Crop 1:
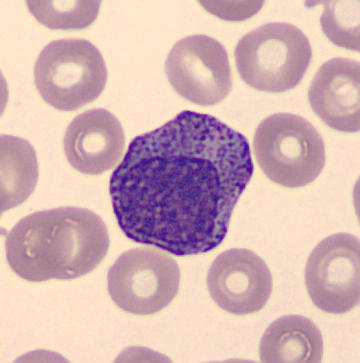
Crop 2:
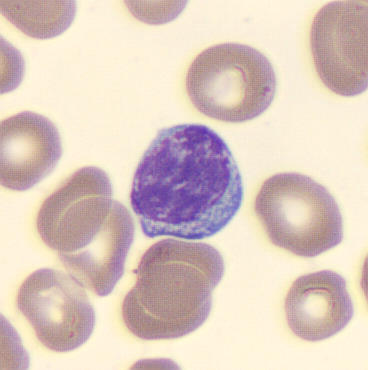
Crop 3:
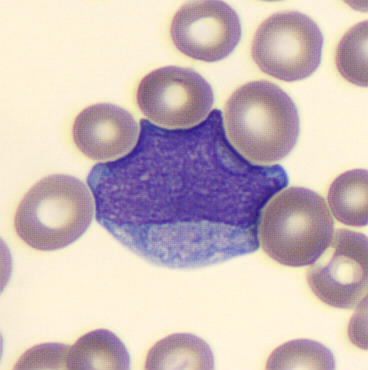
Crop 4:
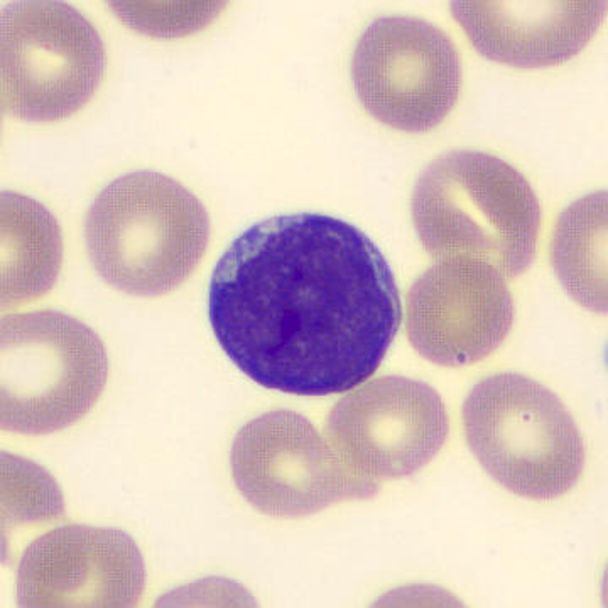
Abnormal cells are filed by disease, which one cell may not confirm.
Separate pictures from peripheral blood smears.
Crop 1: promyelocyte
Crop 2: chronic lymphocytic leukemia cell
Crop 3: myeloblast
Crop 4: undifferentiated blast